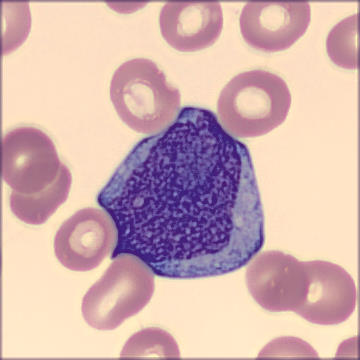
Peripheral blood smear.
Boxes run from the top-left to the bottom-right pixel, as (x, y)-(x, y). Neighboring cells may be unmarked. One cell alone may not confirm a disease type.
Undifferentiated blast: (95, 104)-(268, 281)